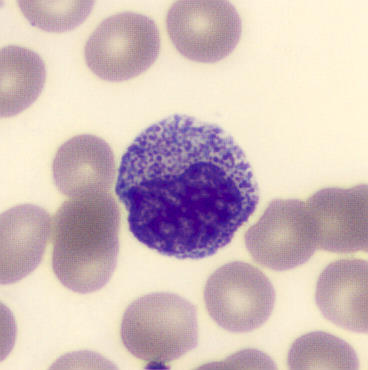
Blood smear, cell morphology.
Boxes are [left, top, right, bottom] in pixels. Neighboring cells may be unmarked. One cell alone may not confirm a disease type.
Myelocyte: [114, 111, 261, 262]